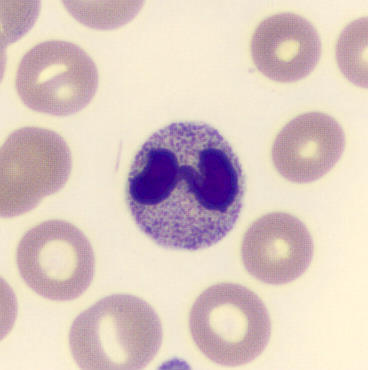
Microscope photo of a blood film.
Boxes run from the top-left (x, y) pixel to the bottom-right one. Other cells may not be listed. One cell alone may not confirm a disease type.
(124, 118) to (248, 253): neutrophil